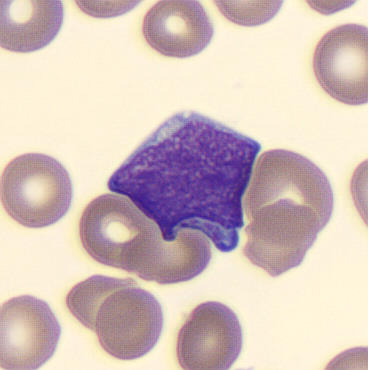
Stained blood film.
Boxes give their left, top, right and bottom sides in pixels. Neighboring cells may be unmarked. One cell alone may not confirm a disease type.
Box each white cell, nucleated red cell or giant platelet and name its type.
Myeloblast: left=104, top=105, right=262, bottom=250